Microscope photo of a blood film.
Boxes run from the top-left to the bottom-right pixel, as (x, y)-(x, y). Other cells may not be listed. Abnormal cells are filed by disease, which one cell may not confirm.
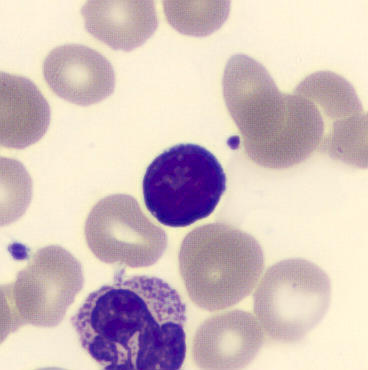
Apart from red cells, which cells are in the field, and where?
Neutrophil: (64, 265)-(200, 366)
Chronic lymphocytic leukemia cell: (140, 139)-(228, 228)